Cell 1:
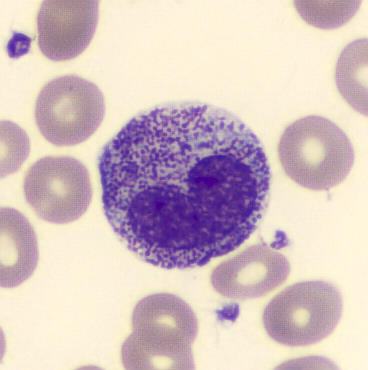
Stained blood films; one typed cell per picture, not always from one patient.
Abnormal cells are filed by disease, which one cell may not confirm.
Metamyelocyte.
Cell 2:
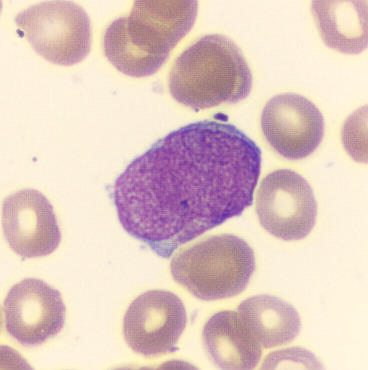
Acute promyelocytic leukemia (AML-M3) cell.
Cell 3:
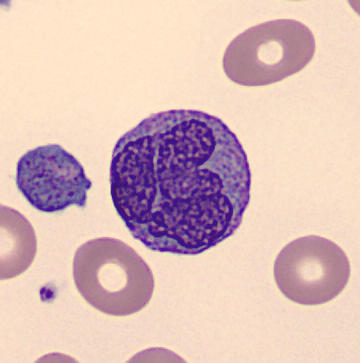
Monoblast.
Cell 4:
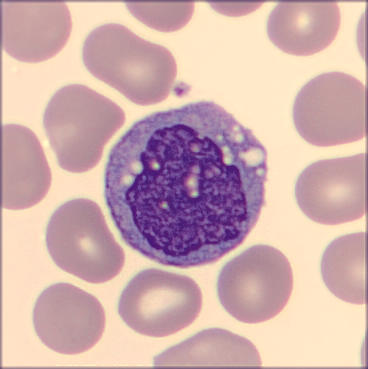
Monocyte.
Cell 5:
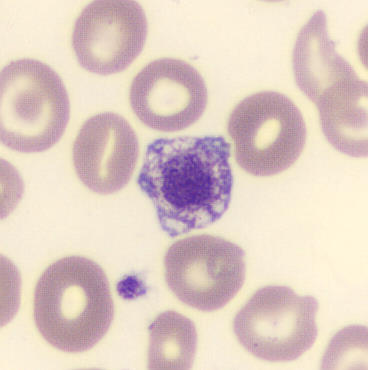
Giant platelet.
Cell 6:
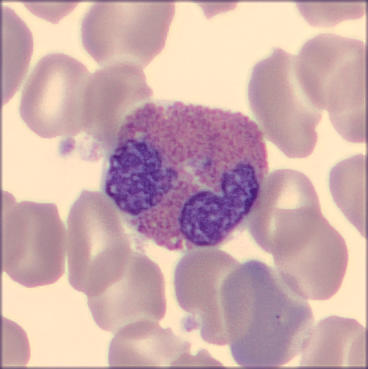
Eosinophil.